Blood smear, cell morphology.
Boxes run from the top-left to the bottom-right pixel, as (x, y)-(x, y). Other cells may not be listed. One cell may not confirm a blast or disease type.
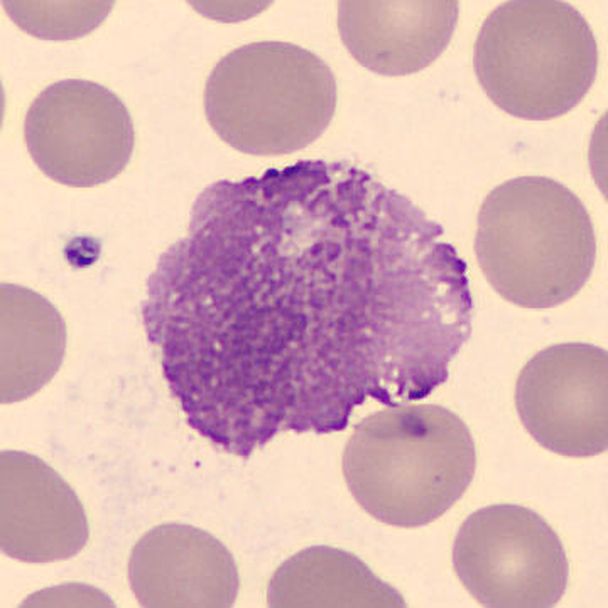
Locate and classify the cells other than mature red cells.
Lysed cell: (140, 151)-(476, 455)